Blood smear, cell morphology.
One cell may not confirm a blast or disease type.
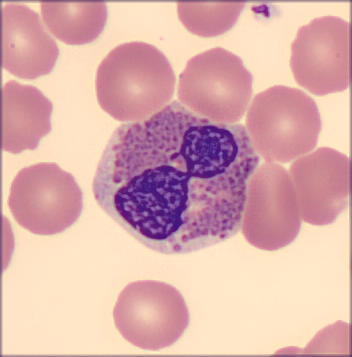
Eosinophil.